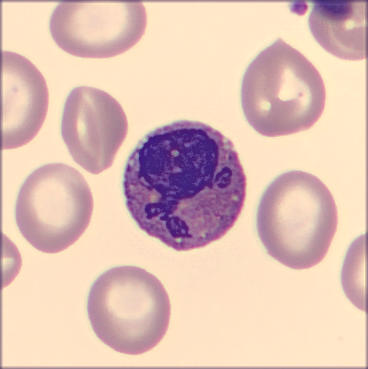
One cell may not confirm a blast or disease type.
Blood smear, cell morphology.
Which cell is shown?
Eosinophil.